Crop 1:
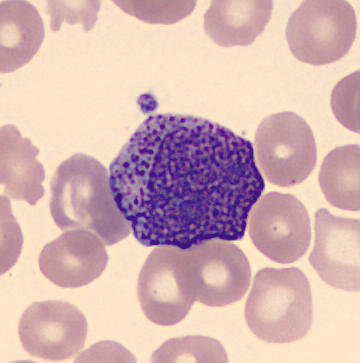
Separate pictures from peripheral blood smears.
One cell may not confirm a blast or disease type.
Myelocyte.
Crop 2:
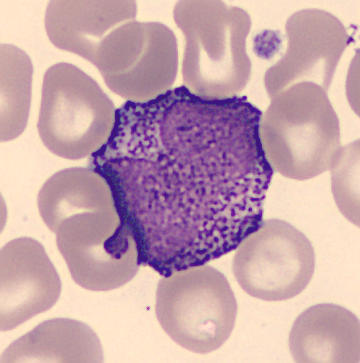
Promyelocyte.